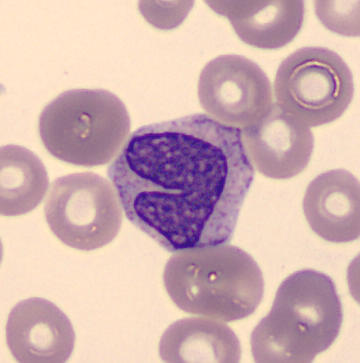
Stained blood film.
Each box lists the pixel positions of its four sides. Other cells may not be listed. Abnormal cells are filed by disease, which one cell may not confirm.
Metamyelocyte: left=109, top=112, right=255, bottom=255